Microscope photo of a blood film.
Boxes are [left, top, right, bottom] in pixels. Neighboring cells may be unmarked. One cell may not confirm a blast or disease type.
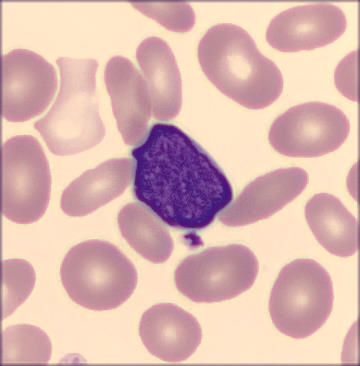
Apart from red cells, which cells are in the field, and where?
Lymphoblast: [129, 121, 231, 230]